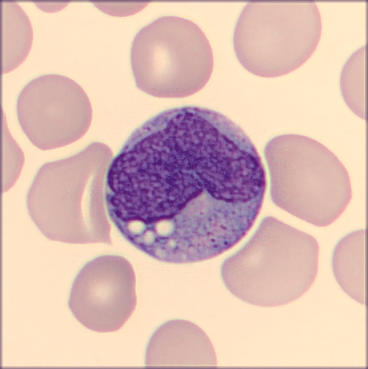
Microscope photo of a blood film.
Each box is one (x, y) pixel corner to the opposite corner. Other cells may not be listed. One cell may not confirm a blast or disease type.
(100, 104) to (267, 266): monocyte